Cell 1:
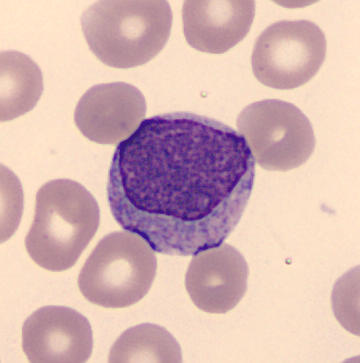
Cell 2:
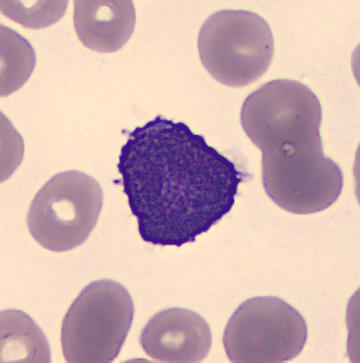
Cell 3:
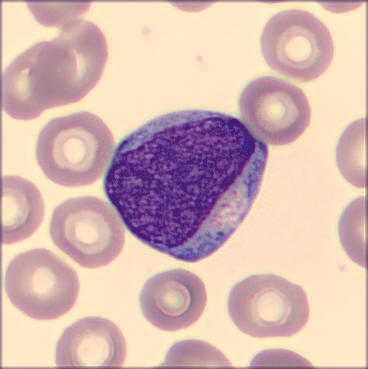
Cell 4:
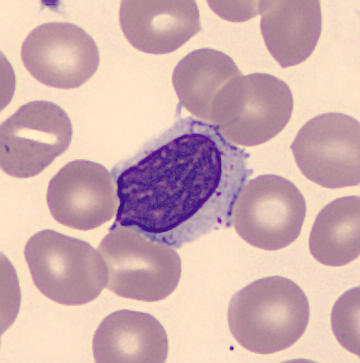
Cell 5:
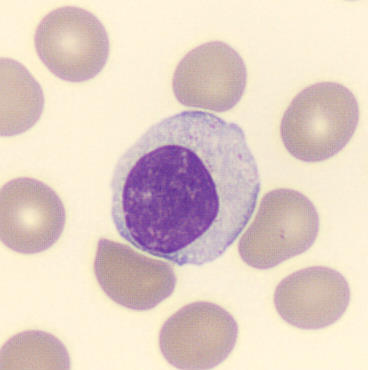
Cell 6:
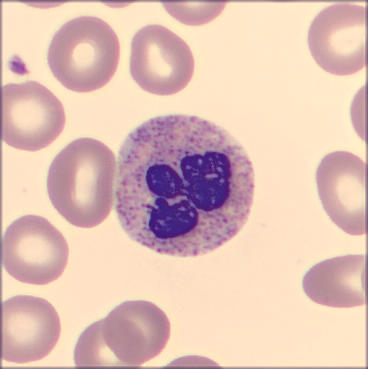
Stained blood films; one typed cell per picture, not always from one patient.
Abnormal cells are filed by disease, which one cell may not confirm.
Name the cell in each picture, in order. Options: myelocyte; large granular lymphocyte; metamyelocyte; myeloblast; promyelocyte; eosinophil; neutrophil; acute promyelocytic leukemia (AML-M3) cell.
Cell 1: myelocyte
Cell 2: acute promyelocytic leukemia (AML-M3) cell
Cell 3: myeloblast
Cell 4: large granular lymphocyte
Cell 5: large granular lymphocyte
Cell 6: neutrophil